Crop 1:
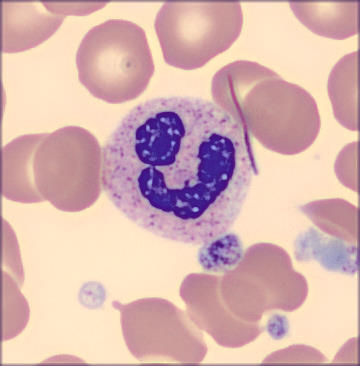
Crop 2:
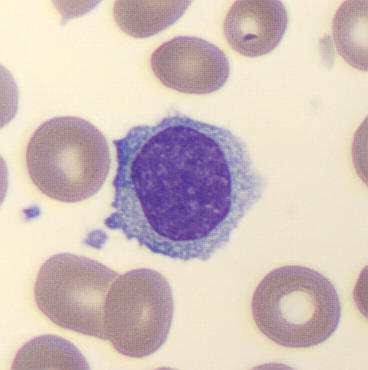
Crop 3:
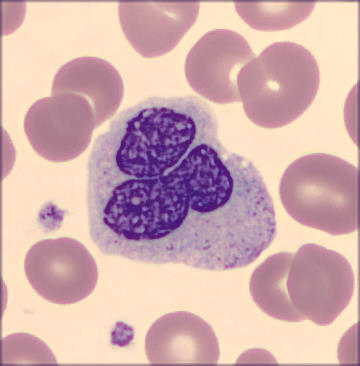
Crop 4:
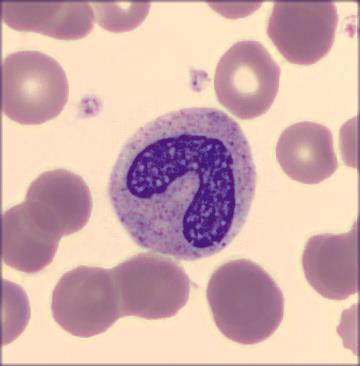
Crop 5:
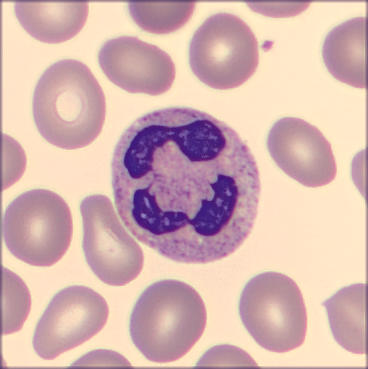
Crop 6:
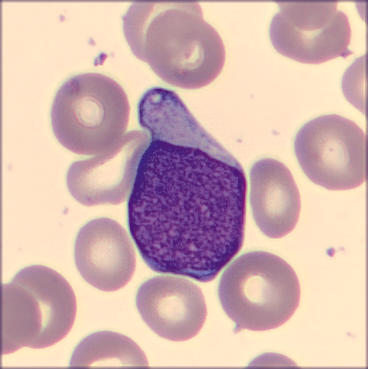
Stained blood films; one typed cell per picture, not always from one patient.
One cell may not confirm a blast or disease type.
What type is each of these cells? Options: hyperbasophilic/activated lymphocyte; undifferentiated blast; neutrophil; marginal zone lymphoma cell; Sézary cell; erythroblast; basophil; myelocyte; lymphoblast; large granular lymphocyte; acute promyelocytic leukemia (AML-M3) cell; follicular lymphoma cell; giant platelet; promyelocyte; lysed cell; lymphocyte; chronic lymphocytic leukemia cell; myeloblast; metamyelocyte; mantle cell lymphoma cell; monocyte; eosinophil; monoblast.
Crop 1: neutrophil
Crop 2: hyperbasophilic/activated lymphocyte
Crop 3: monocyte
Crop 4: neutrophil
Crop 5: neutrophil
Crop 6: myeloblast